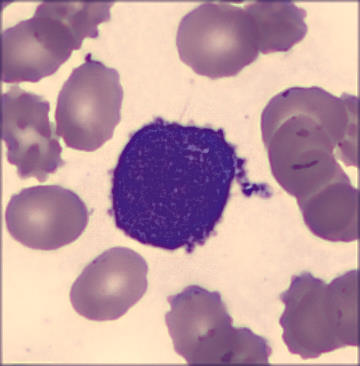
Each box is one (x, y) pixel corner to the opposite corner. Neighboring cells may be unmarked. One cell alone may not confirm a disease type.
Stained blood film.
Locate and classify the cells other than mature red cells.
Acute promyelocytic leukemia (AML-M3) cell: (106, 116) to (237, 253)